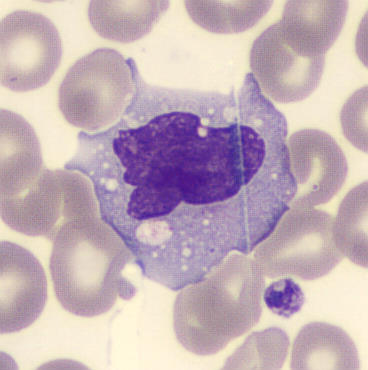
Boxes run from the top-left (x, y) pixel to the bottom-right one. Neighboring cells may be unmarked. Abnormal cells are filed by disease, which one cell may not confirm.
Blood smear, cell morphology.
Monocyte: (83, 82) to (297, 290)